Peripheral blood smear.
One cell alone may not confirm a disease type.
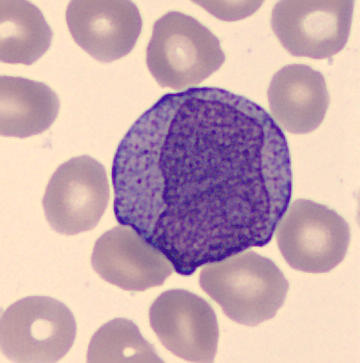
Classified as an acute promyelocytic leukemia (AML-M3) cell.